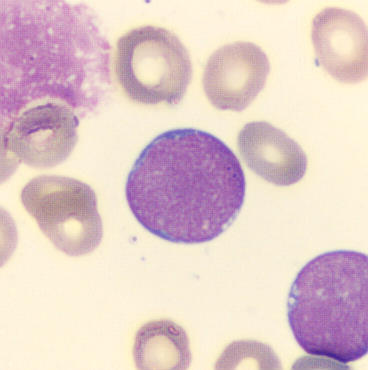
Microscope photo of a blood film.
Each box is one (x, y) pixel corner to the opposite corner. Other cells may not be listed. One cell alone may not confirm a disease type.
(124, 125) to (247, 245): lymphoblast
(281, 236) to (367, 354): lymphoblast